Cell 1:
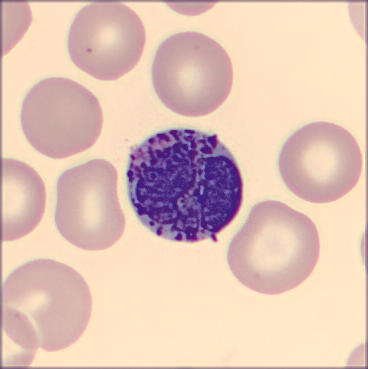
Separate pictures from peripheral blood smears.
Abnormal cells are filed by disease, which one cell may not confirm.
Basophil.
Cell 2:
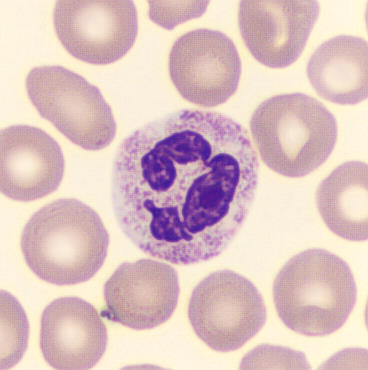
Neutrophil.
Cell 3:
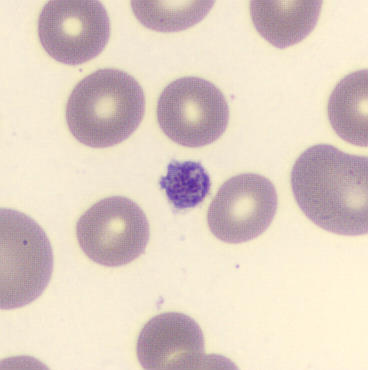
Giant platelet.
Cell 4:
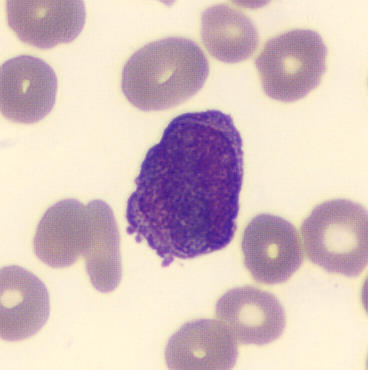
Acute promyelocytic leukemia (AML-M3) cell.